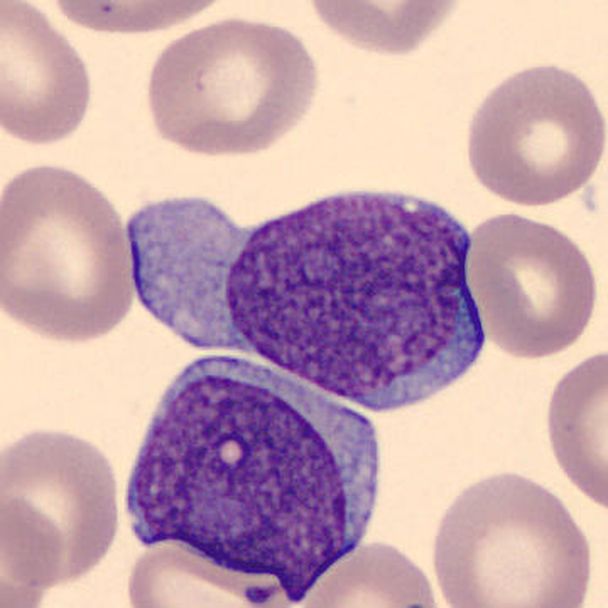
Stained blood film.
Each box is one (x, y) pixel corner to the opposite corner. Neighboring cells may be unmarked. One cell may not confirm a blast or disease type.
Myeloblast: (126, 352) to (381, 608)
Myeloblast: (227, 187) to (485, 416)